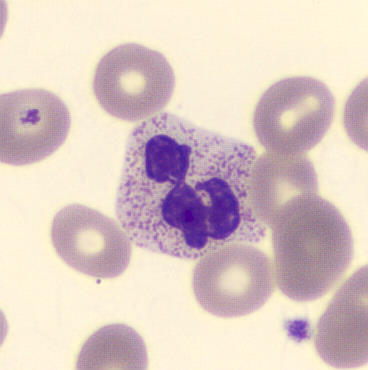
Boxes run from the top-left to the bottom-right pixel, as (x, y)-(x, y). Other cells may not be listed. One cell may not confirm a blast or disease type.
Blood smear, cell morphology.
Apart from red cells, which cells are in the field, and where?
Neutrophil: (113, 110)-(263, 262)